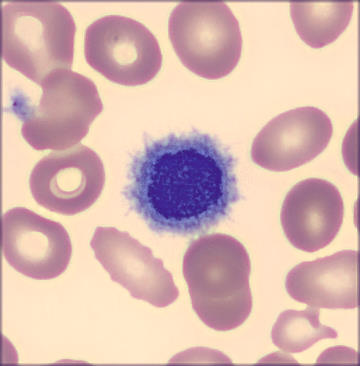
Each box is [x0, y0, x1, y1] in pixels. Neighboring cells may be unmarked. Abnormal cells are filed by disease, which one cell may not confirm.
Microscope photo of a blood film.
Giant platelet: [124, 127, 239, 237]